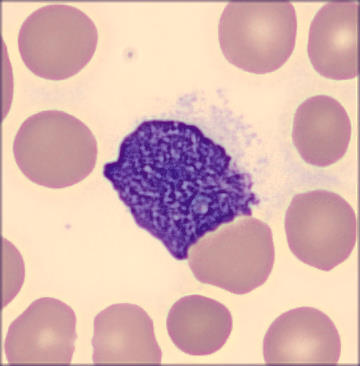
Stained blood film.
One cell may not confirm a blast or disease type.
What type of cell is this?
This is a lysed cell.